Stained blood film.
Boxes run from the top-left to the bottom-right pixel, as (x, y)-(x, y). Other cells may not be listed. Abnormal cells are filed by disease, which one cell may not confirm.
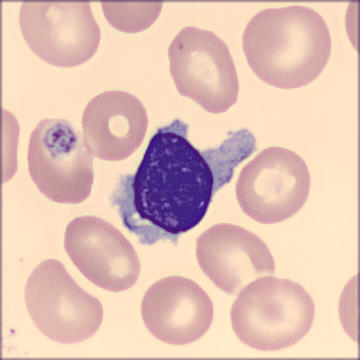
Large granular lymphocyte: (116, 119)-(218, 246)